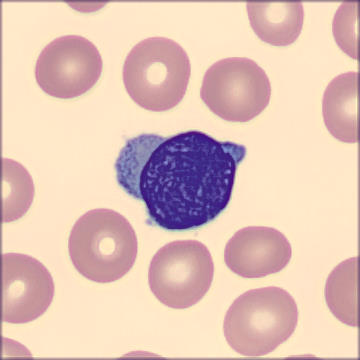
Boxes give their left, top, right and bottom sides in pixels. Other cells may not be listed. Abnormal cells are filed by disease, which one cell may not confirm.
Microscope photo of a blood film.
Sézary cell: left=114, top=129, right=245, bottom=232